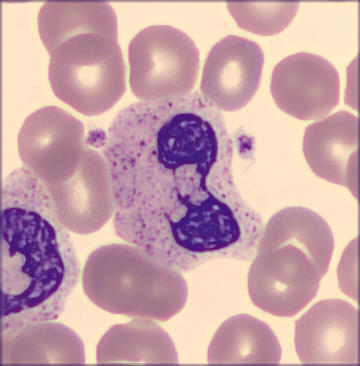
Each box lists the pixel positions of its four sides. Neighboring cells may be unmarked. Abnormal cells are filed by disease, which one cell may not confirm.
Microscope photo of a blood film.
Neutrophil: left=104, top=90, right=258, bottom=273